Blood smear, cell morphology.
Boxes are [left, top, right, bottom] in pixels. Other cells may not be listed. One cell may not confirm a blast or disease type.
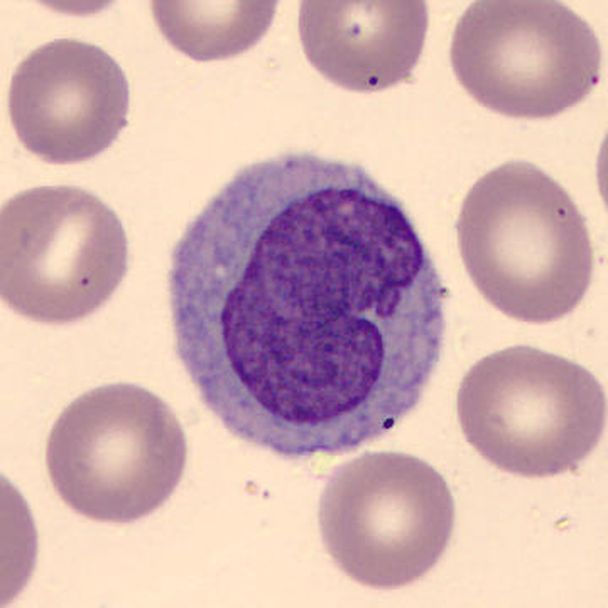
[162, 148, 452, 462]: monocyte